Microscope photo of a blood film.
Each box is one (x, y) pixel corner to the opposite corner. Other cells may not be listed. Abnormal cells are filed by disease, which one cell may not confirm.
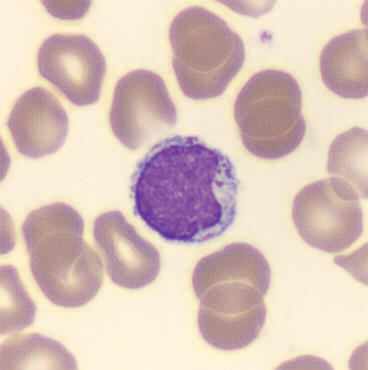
(128, 133) to (241, 246): large granular lymphocyte